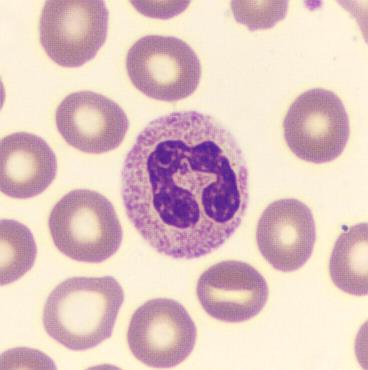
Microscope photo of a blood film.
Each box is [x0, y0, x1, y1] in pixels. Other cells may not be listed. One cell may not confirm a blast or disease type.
Neutrophil: [119, 106, 253, 261]